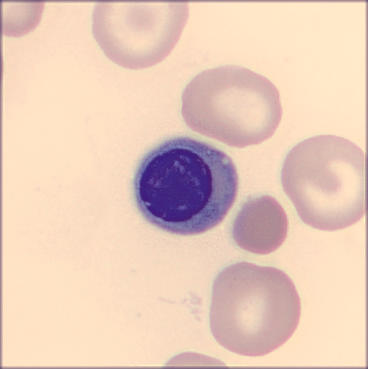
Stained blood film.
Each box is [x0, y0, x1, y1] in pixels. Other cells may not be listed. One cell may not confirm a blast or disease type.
[131, 134, 239, 237]: erythroblast